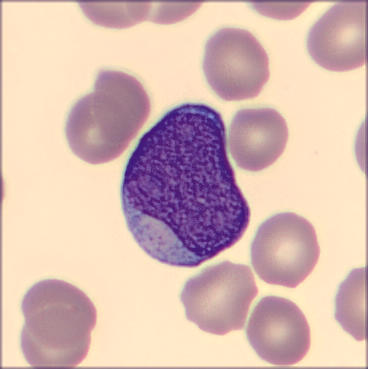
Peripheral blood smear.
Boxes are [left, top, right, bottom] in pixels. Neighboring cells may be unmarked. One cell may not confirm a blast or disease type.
Myeloblast: [117, 103, 253, 267]